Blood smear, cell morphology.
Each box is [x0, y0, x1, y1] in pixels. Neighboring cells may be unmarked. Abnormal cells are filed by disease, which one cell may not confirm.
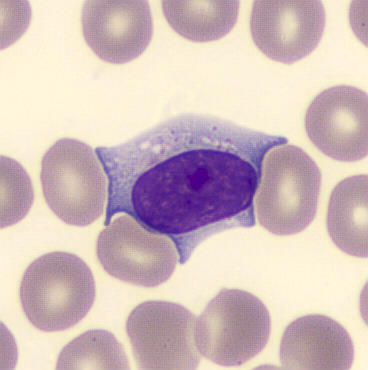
Hyperbasophilic/activated lymphocyte: [99, 113, 274, 264]